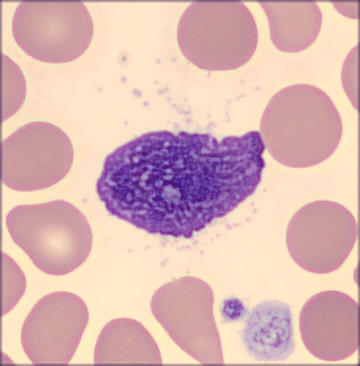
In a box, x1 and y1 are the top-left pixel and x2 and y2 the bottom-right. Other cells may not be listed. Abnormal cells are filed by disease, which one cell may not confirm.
Blood smear, cell morphology.
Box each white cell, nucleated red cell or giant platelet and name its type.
Lysed cell: x1=93 y1=126 x2=268 y2=243